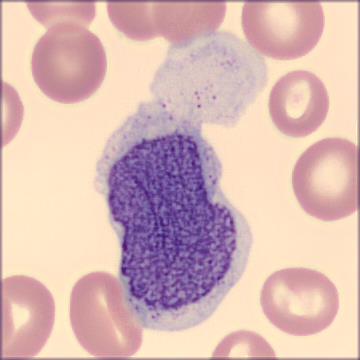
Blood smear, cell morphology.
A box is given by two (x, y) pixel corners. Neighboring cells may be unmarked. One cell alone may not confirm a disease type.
(93, 96)-(255, 335): monoblast